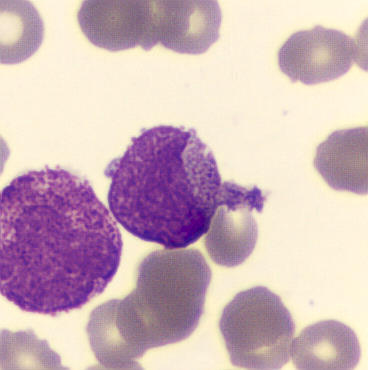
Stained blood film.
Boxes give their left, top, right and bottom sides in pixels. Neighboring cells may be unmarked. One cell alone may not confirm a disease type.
left=104, top=95, right=228, bottom=248: acute promyelocytic leukemia (AML-M3) cell